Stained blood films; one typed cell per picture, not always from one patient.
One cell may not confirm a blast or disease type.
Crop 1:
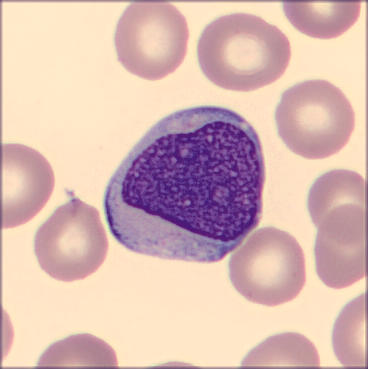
Undifferentiated blast.
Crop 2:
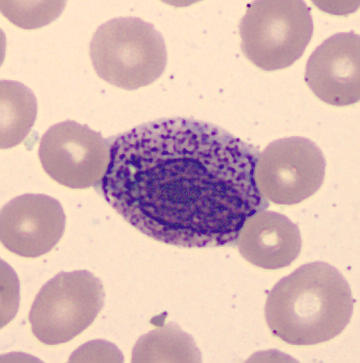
Myelocyte.